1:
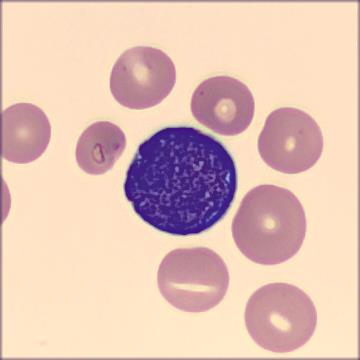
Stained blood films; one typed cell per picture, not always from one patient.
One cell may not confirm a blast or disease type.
Lymphoblast.
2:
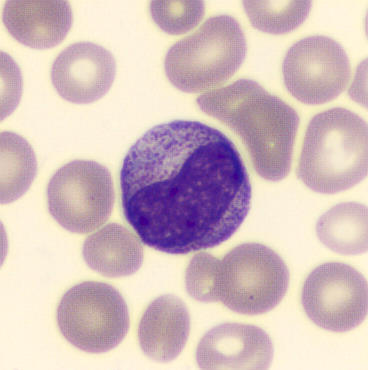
Metamyelocyte.